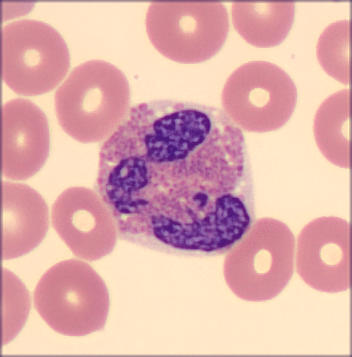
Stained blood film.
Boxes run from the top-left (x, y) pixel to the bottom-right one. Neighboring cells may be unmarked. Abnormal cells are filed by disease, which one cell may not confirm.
Eosinophil: (96, 95) to (256, 258)